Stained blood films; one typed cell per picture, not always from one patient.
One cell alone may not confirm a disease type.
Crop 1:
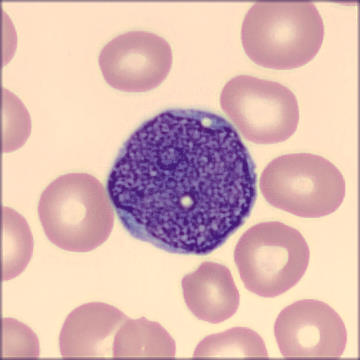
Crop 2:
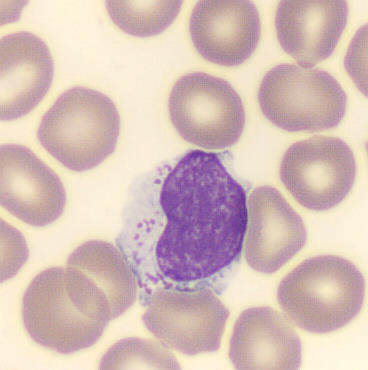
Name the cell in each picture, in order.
Crop 1: undifferentiated blast
Crop 2: large granular lymphocyte